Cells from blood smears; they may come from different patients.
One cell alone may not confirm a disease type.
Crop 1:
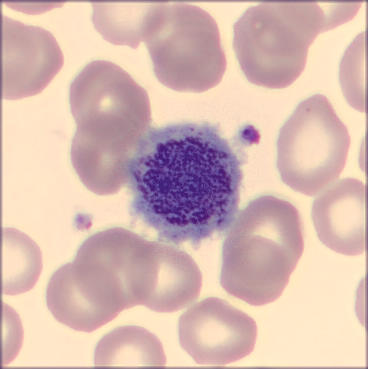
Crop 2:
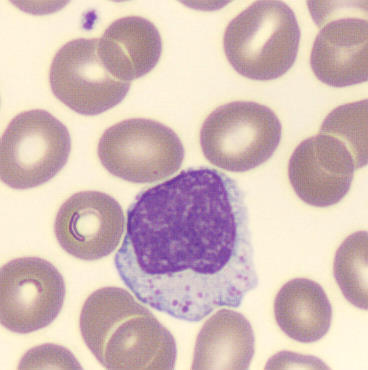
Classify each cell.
Crop 1: giant platelet
Crop 2: large granular lymphocyte